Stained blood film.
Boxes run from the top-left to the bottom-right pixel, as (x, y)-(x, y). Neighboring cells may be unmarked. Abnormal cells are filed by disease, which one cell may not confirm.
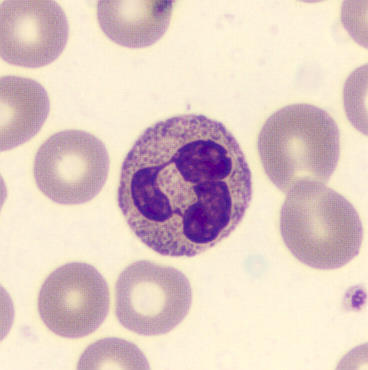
(115, 112)-(255, 261): neutrophil